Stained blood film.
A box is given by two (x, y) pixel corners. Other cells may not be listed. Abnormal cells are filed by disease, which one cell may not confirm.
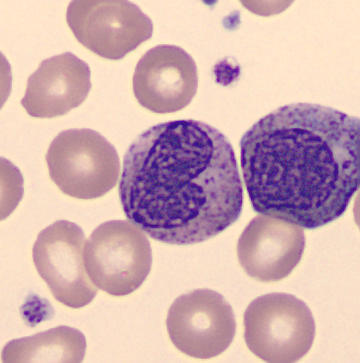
(119, 117)-(244, 247): metamyelocyte